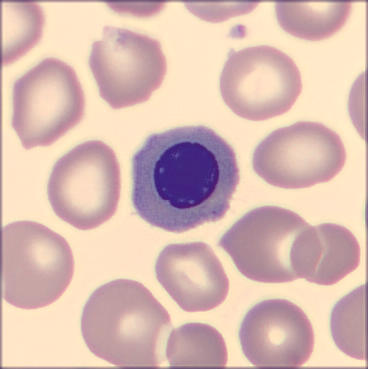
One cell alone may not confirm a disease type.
Microscope photo of a blood film.
This is an erythroblast.